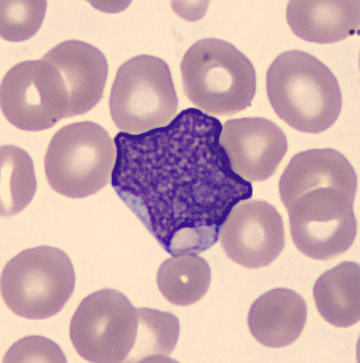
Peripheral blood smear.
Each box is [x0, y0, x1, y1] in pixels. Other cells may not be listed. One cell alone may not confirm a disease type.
Myeloblast: [109, 104, 248, 258]